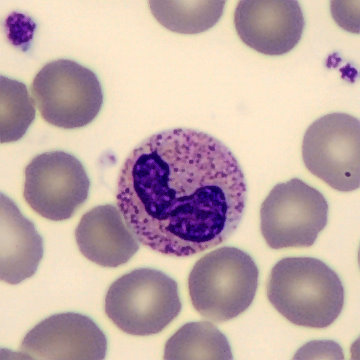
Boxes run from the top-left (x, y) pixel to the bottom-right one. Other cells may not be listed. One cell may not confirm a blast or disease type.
Microscope photo of a blood film.
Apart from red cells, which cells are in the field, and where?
Neutrophil: (114, 123) to (250, 260)